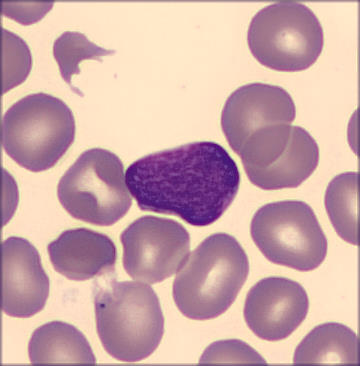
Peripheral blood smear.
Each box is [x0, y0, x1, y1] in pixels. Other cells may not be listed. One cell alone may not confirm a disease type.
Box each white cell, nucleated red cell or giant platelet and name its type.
Follicular lymphoma cell: [124, 138, 240, 227]